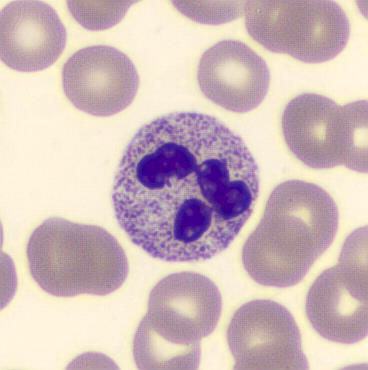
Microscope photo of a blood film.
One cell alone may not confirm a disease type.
This is a neutrophil.